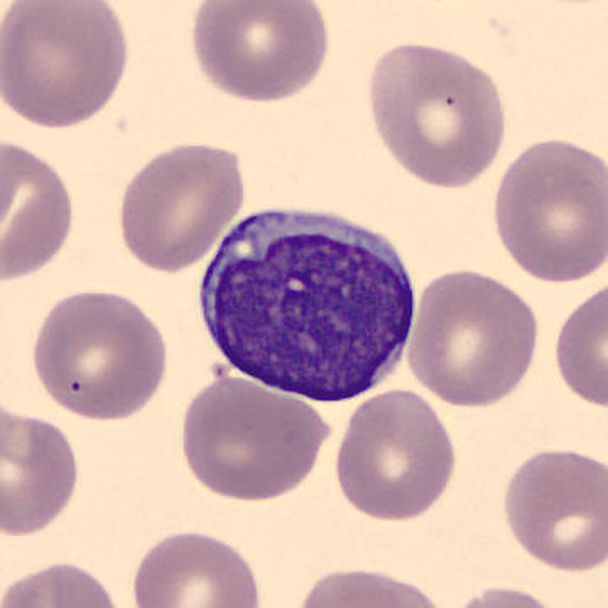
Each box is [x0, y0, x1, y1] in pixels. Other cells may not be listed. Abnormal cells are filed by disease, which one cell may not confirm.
Peripheral blood smear.
[201, 204, 416, 404]: marginal zone lymphoma cell